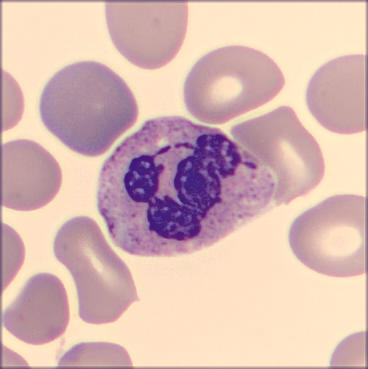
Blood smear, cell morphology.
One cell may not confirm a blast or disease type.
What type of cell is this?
The cell is a neutrophil.